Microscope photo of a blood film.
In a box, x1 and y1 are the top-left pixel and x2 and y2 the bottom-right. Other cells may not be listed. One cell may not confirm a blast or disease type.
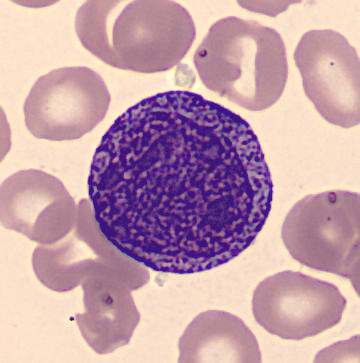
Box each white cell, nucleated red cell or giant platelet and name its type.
Promyelocyte: x1=84 y1=86 x2=270 y2=279